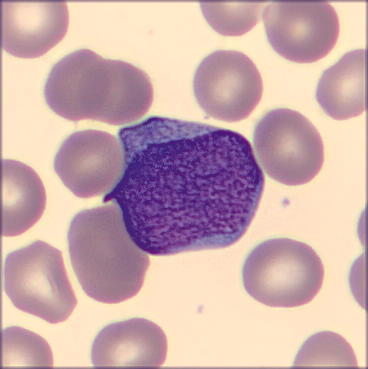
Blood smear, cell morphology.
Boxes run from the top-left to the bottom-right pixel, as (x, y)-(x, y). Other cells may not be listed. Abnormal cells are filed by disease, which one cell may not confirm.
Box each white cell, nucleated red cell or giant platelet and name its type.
Myeloblast: (105, 115)-(265, 257)